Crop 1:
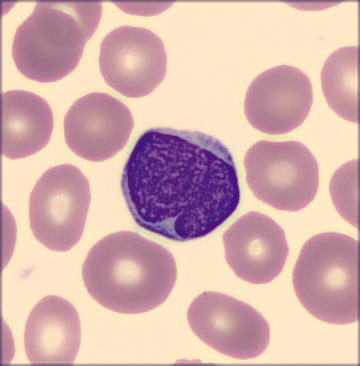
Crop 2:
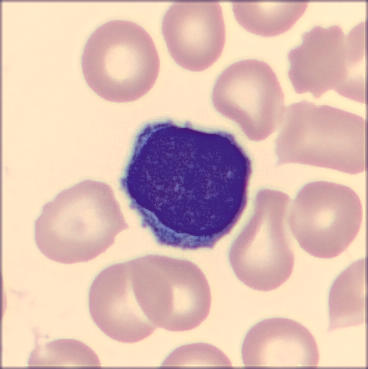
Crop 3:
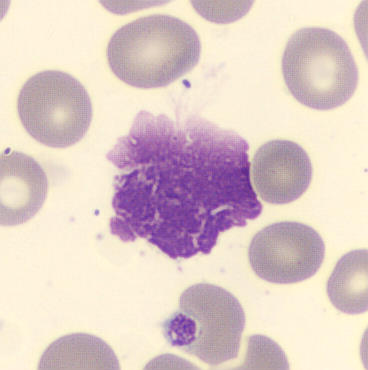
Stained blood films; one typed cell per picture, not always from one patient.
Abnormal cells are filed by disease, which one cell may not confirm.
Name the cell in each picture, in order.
Crop 1: follicular lymphoma cell
Crop 2: Sézary cell
Crop 3: lysed cell